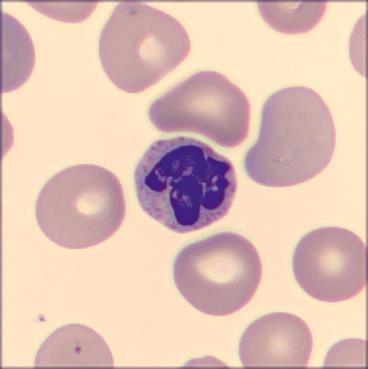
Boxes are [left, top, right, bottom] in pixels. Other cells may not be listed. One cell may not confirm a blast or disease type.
Stained blood film.
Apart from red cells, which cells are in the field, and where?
Neutrophil: [132, 134, 237, 234]